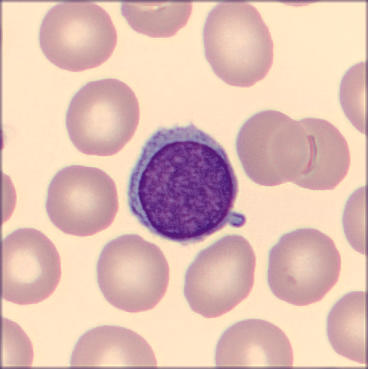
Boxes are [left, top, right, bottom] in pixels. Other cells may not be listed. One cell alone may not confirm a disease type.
Stained blood film.
Lymphocyte: [125, 122, 239, 244]